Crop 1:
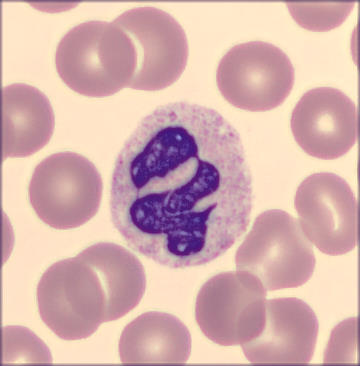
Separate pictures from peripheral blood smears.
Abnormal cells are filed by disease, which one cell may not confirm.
Neutrophil.
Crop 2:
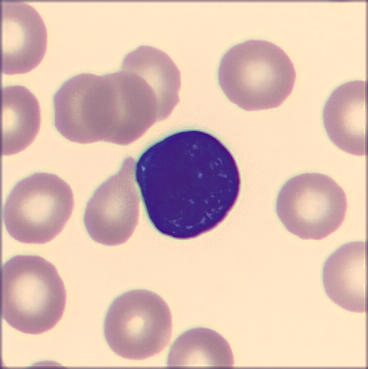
Lymphoblast.
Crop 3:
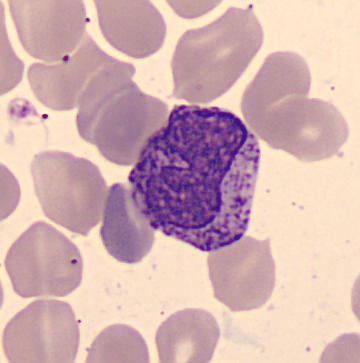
Metamyelocyte.
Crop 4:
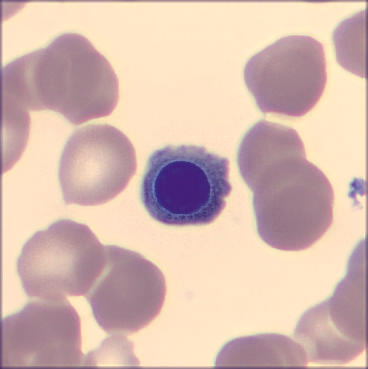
Erythroblast.
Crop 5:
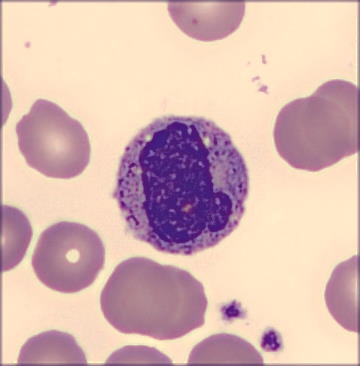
Myelocyte.
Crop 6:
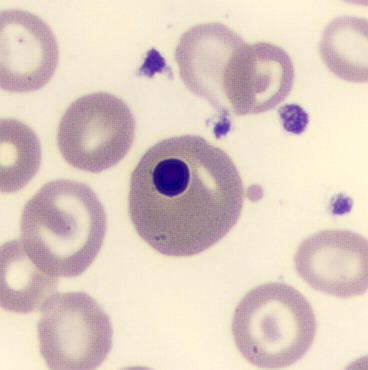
Erythroblast.